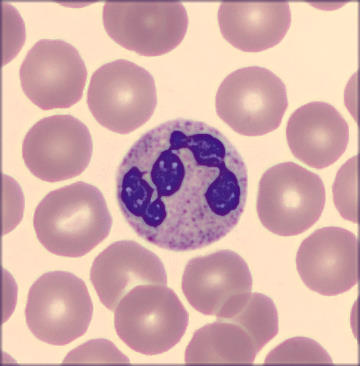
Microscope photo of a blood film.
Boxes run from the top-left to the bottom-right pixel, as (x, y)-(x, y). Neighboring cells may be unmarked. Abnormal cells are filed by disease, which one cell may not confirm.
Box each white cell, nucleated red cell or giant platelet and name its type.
Neutrophil: (114, 116)-(251, 254)